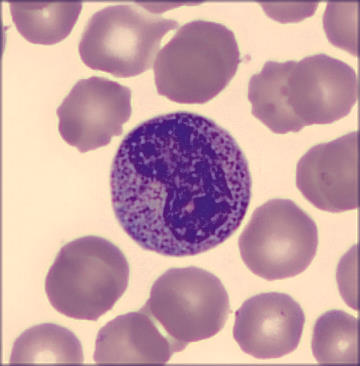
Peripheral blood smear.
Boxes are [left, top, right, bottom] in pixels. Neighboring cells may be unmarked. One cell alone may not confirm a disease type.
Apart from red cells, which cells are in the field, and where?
Metamyelocyte: [107, 110, 253, 259]